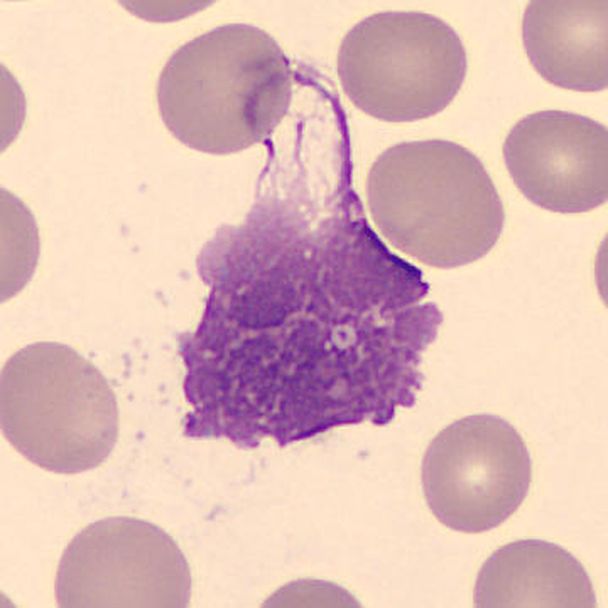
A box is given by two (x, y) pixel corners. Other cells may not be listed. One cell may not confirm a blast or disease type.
Microscope photo of a blood film.
Lysed cell: (176, 201)-(440, 455)